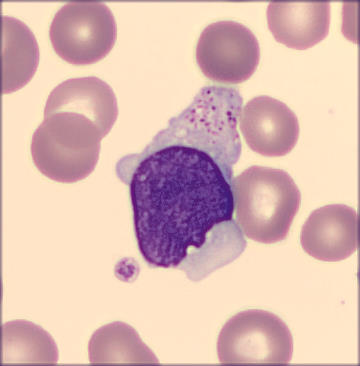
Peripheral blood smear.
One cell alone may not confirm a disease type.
Large granular lymphocyte.